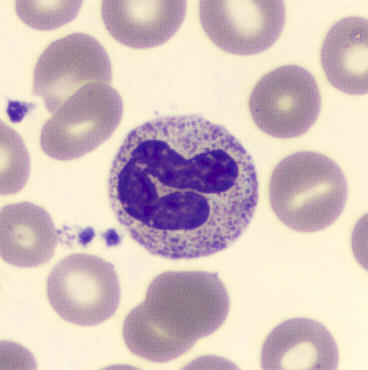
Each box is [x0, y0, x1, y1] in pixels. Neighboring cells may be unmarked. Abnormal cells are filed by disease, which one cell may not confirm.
Blood smear, cell morphology.
Neutrophil: [106, 112, 261, 262]